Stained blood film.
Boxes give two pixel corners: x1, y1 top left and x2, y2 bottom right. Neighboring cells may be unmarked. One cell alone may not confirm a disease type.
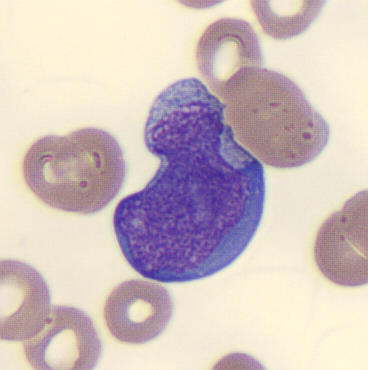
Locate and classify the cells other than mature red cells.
Myeloblast: x1=111 y1=90 x2=269 y2=288